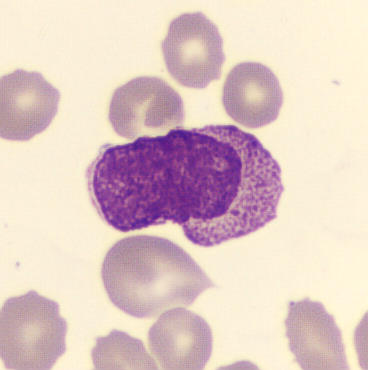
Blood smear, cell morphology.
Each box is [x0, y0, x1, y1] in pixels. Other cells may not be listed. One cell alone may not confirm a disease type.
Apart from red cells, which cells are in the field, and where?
Acute promyelocytic leukemia (AML-M3) cell: [89, 122, 283, 250]